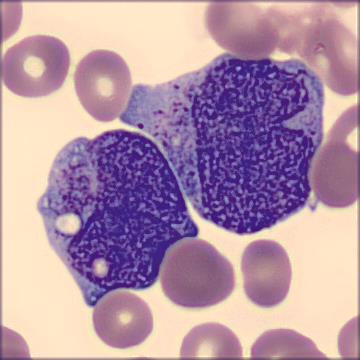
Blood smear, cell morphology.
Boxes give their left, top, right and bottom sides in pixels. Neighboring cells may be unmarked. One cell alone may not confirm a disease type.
left=34, top=129, right=200, bottom=307: acute promyelocytic leukemia (AML-M3) cell
left=132, top=52, right=321, bottom=232: acute promyelocytic leukemia (AML-M3) cell